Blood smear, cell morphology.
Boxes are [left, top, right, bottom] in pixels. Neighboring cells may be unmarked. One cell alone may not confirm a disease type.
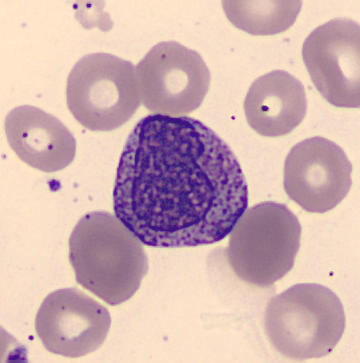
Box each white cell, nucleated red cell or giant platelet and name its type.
Metamyelocyte: [111, 110, 248, 250]